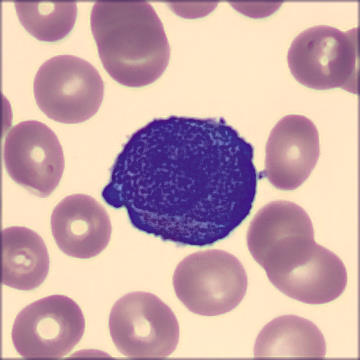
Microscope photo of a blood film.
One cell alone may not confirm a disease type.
Classified as an acute promyelocytic leukemia (AML-M3) cell.